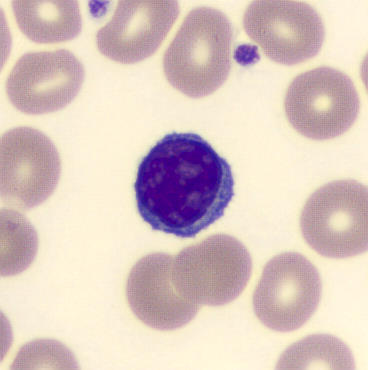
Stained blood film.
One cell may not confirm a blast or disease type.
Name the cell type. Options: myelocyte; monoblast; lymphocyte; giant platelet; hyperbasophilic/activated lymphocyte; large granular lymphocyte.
This is a lymphocyte.